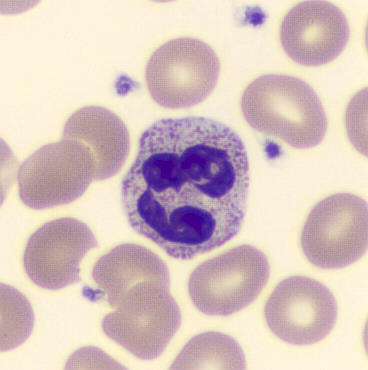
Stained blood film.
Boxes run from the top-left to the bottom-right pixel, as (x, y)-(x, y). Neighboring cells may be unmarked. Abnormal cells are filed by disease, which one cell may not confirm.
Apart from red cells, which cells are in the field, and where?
Neutrophil: (121, 114)-(254, 262)